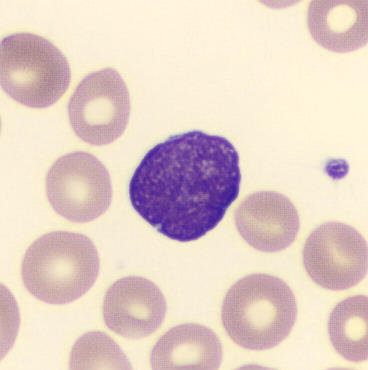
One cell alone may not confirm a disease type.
Peripheral blood smear.
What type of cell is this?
This is a mantle cell lymphoma cell.